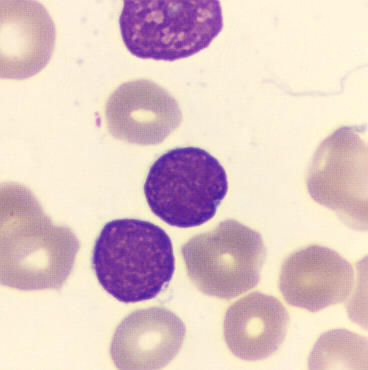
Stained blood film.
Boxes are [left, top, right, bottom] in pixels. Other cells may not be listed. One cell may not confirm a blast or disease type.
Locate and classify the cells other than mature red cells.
3 cells are marked: follicular lymphoma cell (2) and lysed cell (1).
Follicular lymphoma cell: [89, 215, 176, 304]
Lysed cell: [107, 0, 223, 52]
Follicular lymphoma cell: [140, 142, 231, 228]